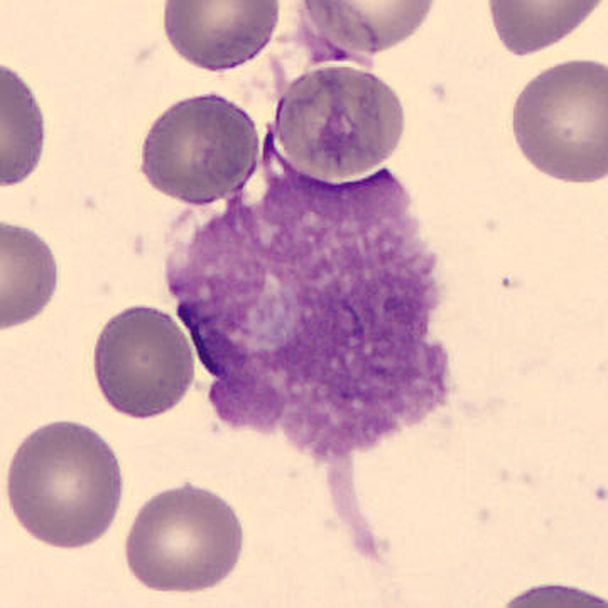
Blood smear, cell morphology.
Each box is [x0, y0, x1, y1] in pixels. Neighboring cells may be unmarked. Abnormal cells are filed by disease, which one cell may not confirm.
[167, 170, 446, 539]: lysed cell